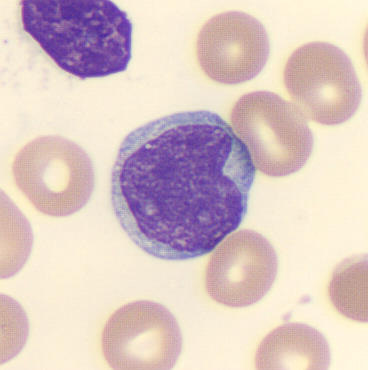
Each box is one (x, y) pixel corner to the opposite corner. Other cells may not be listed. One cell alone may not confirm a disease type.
Peripheral blood smear.
Lymphoblast: (105, 107) to (256, 262)